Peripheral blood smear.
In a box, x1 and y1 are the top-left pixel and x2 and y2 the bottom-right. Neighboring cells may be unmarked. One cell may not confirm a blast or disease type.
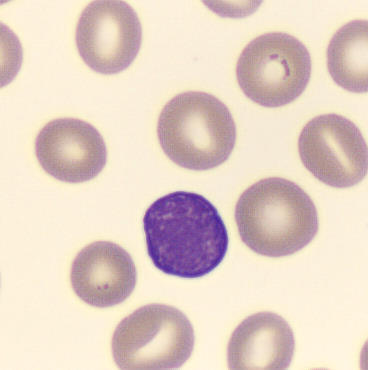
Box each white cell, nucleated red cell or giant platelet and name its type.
Follicular lymphoma cell: x1=140 y1=187 x2=230 y2=279